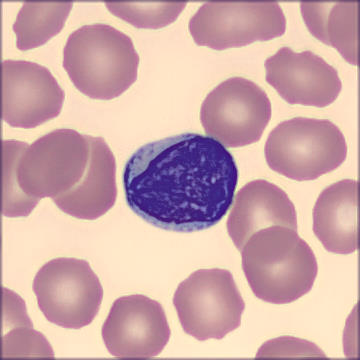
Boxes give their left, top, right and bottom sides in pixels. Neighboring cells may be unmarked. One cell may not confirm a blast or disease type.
Microscope photo of a blood film.
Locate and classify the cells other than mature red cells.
Chronic lymphocytic leukemia cell: left=123, top=132, right=239, bottom=235